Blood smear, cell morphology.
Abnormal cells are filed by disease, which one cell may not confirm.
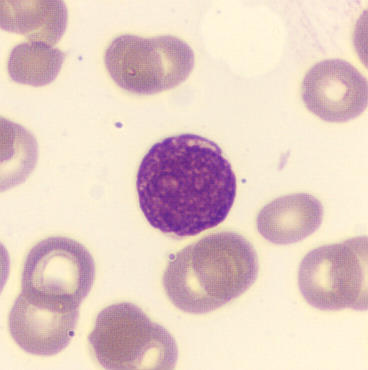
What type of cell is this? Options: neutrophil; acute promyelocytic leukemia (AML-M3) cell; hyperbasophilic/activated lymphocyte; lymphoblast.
This is a lymphoblast.